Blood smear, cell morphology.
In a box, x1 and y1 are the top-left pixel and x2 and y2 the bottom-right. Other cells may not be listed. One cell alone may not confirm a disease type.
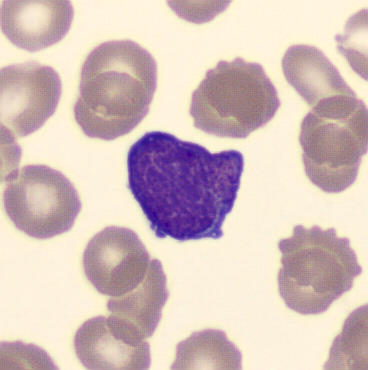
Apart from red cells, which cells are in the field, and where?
Undifferentiated blast: x1=124 y1=128 x2=246 y2=243